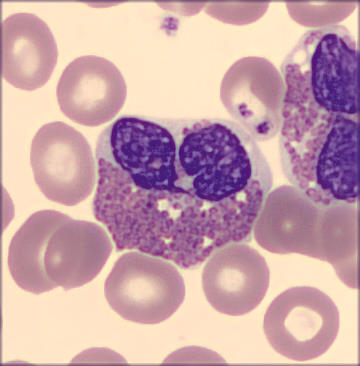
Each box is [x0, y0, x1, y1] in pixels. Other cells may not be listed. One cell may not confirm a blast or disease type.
Peripheral blood smear.
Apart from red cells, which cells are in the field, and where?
Eosinophil: [88, 114, 270, 269]
Eosinophil: [278, 22, 359, 209]